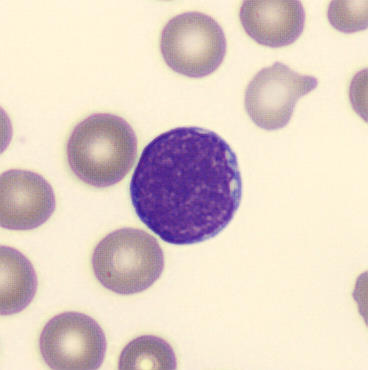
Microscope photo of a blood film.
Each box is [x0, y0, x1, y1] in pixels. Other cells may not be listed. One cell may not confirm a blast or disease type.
[128, 122, 245, 247]: lymphoblast